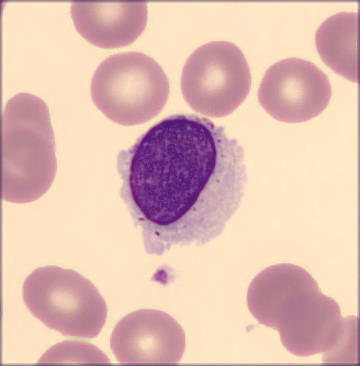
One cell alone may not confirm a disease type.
Microscope photo of a blood film.
This is a large granular lymphocyte.